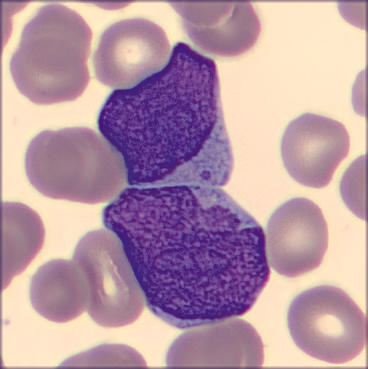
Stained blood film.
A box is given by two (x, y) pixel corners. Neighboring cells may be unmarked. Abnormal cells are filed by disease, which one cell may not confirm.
(98, 44)-(233, 187): myeloblast
(102, 181)-(272, 328): myeloblast